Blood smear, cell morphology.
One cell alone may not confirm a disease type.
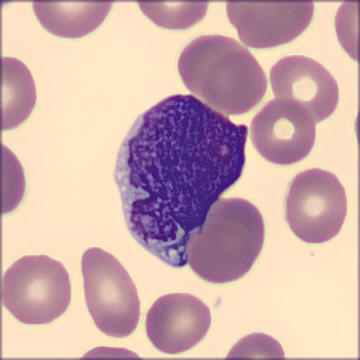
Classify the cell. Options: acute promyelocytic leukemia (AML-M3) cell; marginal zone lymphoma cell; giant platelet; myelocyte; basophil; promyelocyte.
The cell is an acute promyelocytic leukemia (AML-M3) cell.